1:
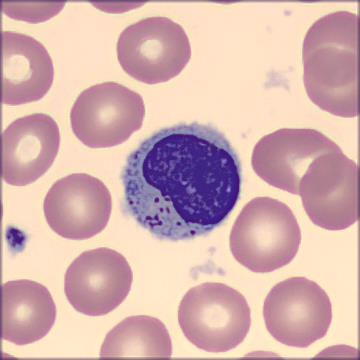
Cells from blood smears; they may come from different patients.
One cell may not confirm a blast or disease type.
Large granular lymphocyte.
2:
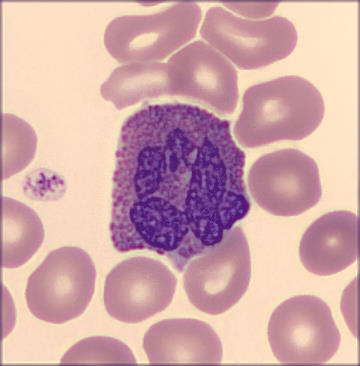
Eosinophil.
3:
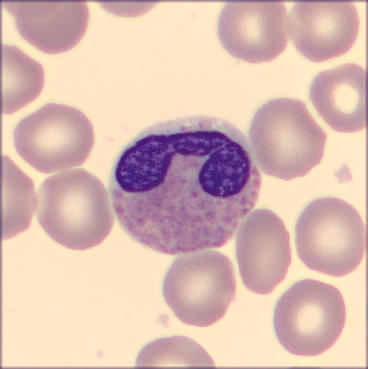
Eosinophil.